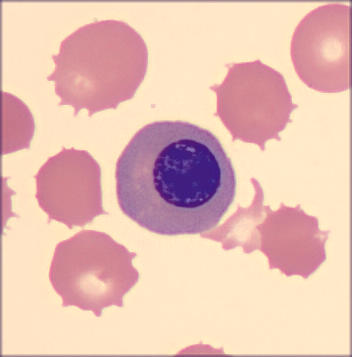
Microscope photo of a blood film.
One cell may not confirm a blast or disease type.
Classified as an erythroblast.